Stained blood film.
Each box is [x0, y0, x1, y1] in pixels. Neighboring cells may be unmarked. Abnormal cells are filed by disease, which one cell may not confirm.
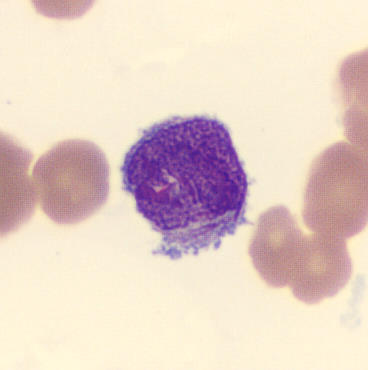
Acute promyelocytic leukemia (AML-M3) cell: [119, 109, 252, 258]